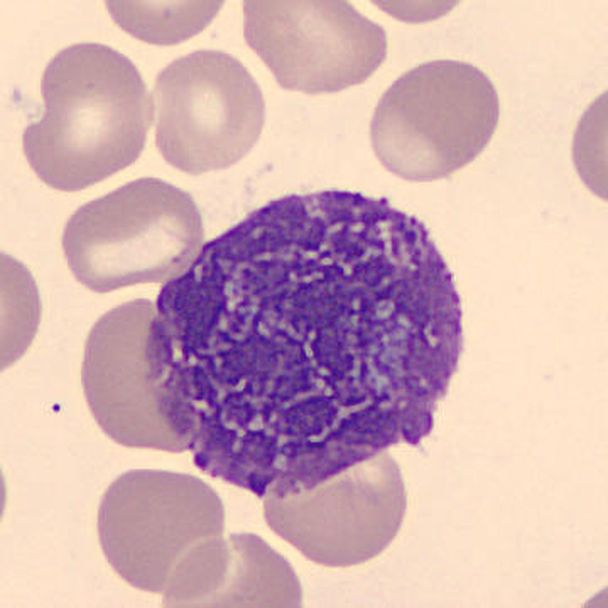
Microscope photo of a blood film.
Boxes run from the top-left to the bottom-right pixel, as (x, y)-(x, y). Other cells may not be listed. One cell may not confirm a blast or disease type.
Lysed cell: (148, 186)-(463, 497)